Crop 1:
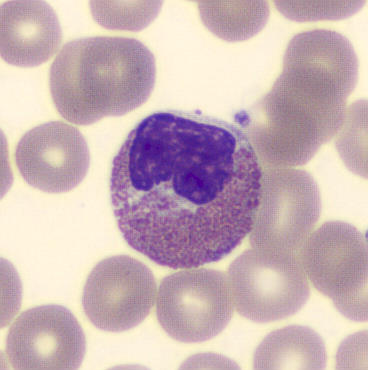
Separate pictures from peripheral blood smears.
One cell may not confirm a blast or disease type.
Eosinophil.
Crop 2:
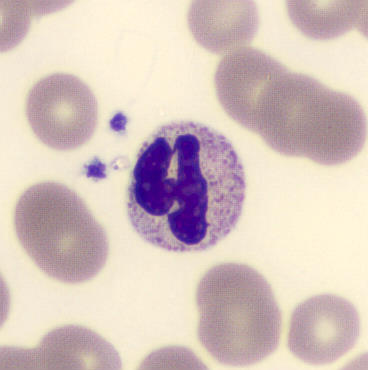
Neutrophil.
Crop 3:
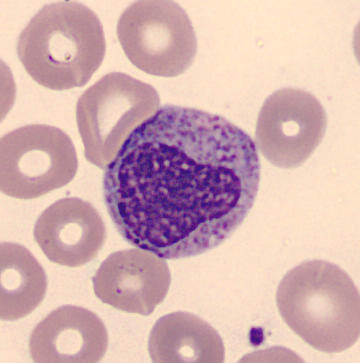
Myelocyte.